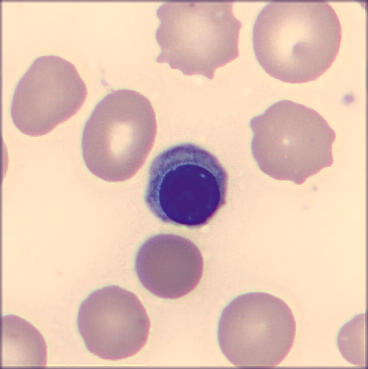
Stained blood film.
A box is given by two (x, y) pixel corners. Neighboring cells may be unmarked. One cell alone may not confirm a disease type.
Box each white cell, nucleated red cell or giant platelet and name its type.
Erythroblast: (142, 142)-(230, 227)